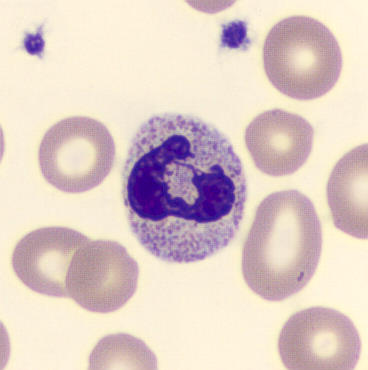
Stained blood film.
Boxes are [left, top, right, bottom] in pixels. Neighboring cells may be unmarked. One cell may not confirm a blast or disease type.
Neutrophil: [121, 111, 251, 266]